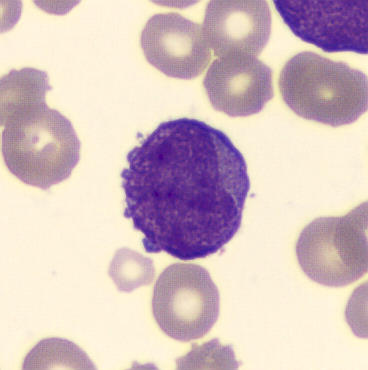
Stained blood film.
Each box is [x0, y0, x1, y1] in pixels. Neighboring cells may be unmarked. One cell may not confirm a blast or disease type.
Acute promyelocytic leukemia (AML-M3) cell: [118, 116, 254, 262]